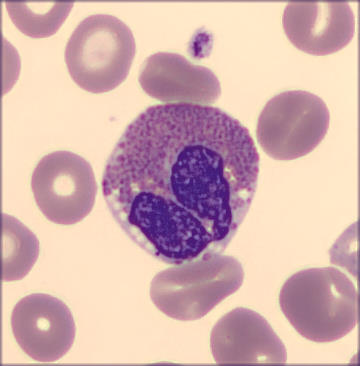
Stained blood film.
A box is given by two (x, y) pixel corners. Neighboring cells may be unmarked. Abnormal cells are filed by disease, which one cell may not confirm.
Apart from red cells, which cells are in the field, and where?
Eosinophil: (99, 102)-(260, 269)